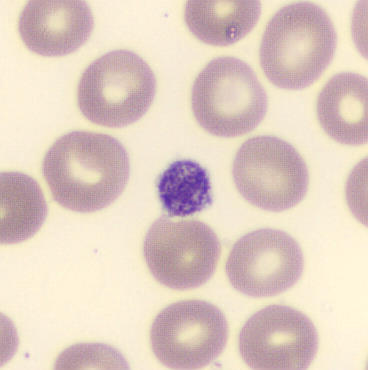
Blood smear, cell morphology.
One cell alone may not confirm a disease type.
Classified as a giant platelet.